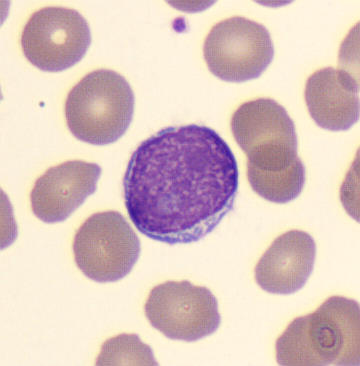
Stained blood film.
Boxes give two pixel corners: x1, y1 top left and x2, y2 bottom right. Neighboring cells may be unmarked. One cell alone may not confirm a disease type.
x1=119 y1=121 x2=241 y2=246: mantle cell lymphoma cell